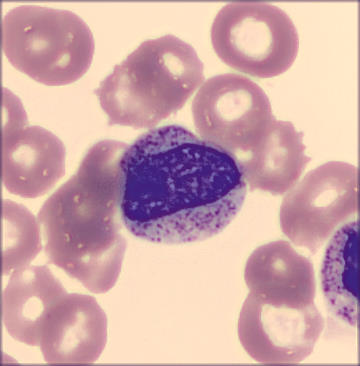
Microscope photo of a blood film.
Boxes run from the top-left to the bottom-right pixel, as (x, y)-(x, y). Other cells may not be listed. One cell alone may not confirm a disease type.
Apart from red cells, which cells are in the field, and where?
Metamyelocyte: (116, 123)-(247, 247)
Metamyelocyte: (318, 214)-(360, 335)